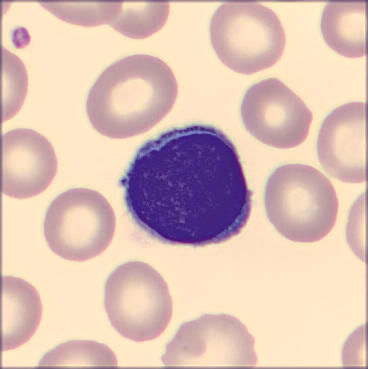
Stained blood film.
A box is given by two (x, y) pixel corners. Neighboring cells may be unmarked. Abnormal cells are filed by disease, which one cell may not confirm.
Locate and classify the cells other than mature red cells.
Sézary cell: (120, 120)-(253, 248)